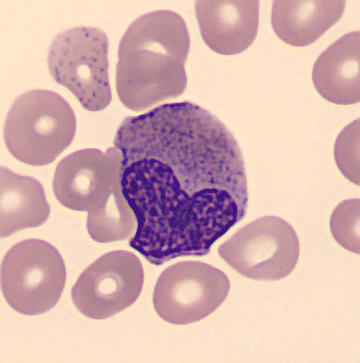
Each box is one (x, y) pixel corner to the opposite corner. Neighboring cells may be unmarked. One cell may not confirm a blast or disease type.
Peripheral blood smear.
Metamyelocyte: (109, 99) to (249, 264)